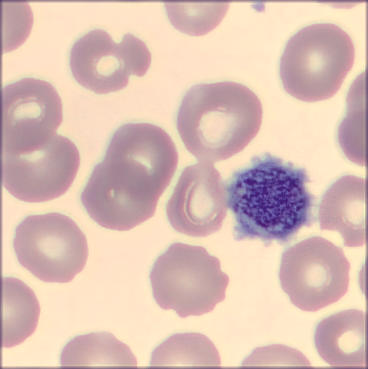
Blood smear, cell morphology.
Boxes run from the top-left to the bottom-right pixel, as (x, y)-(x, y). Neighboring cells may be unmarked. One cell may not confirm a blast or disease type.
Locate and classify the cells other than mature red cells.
Giant platelet: (223, 153)-(314, 245)